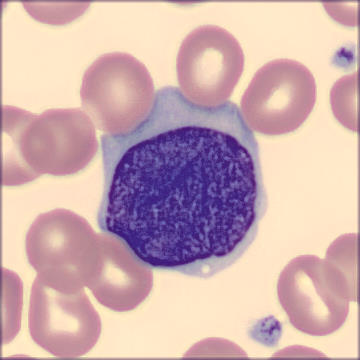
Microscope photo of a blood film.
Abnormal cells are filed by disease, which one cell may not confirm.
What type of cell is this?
The cell is a Sézary cell.